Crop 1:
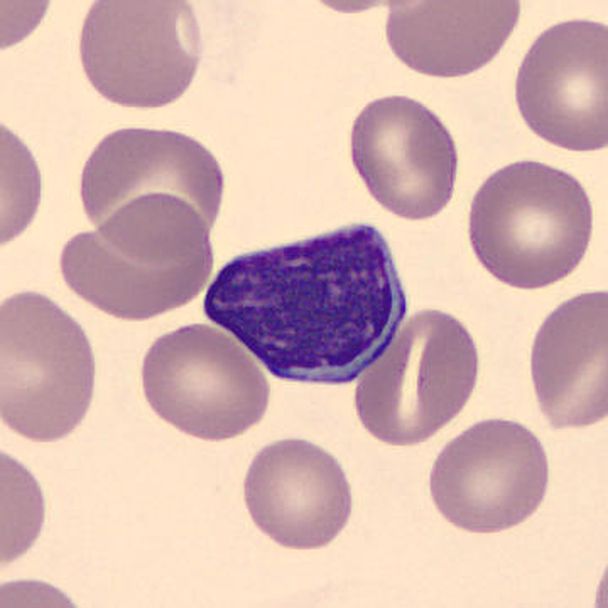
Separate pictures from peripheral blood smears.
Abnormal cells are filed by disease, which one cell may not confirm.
Chronic lymphocytic leukemia cell.
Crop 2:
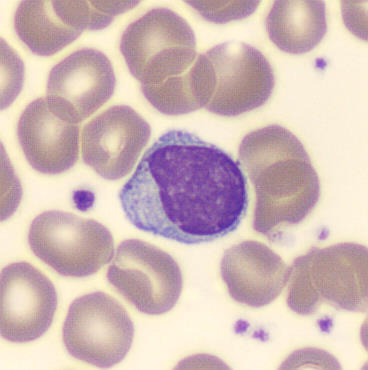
Large granular lymphocyte.
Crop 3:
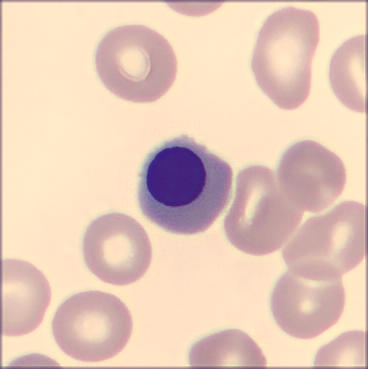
Erythroblast.
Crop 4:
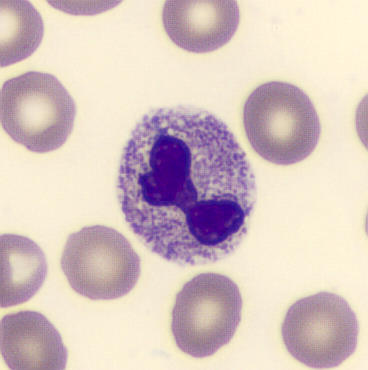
Neutrophil.